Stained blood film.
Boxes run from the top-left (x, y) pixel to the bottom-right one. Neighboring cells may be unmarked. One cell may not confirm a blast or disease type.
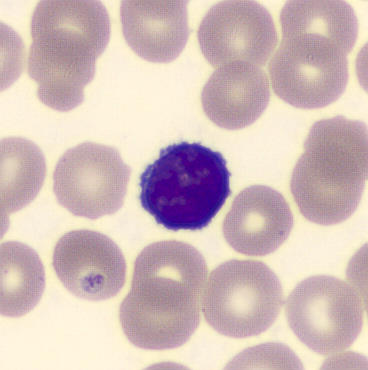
(136, 137) to (234, 232): lymphocyte